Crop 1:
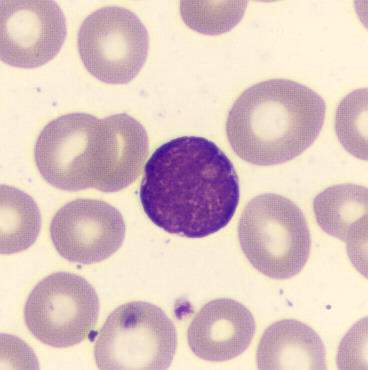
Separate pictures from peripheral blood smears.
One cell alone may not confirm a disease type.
Mantle cell lymphoma cell.
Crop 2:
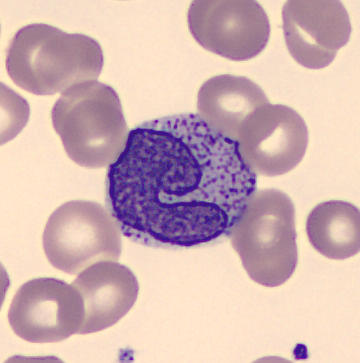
Metamyelocyte.
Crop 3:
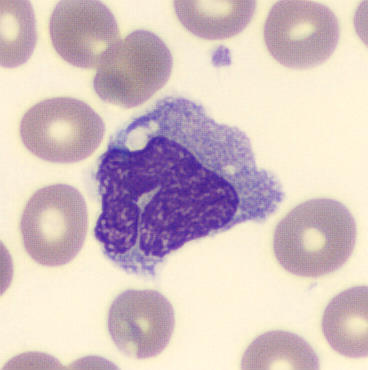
Monocyte.
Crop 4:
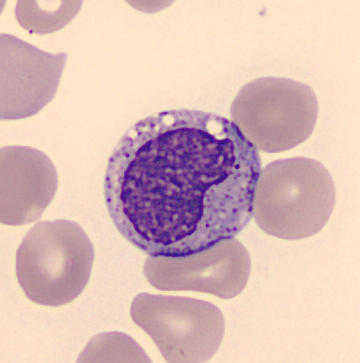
Myelocyte.
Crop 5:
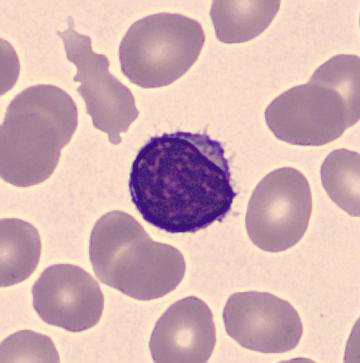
Lymphocyte.
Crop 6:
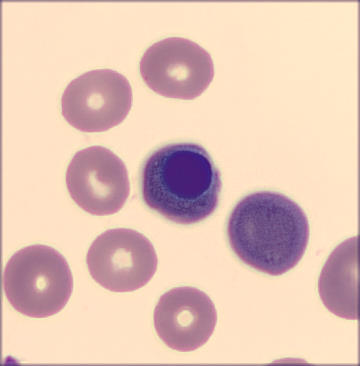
Erythroblast.